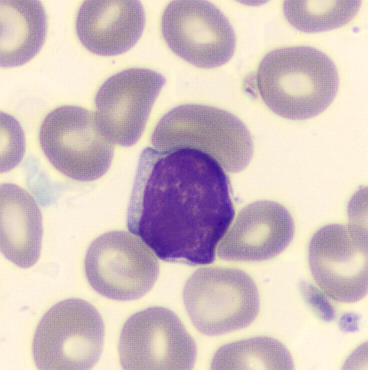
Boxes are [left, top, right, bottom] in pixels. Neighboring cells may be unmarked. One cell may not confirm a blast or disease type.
Blood smear, cell morphology.
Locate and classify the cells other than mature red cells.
Chronic lymphocytic leukemia cell: [125, 119, 239, 267]